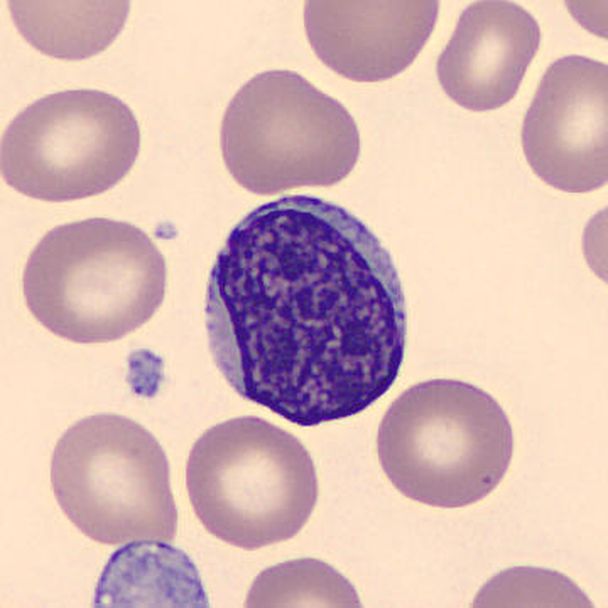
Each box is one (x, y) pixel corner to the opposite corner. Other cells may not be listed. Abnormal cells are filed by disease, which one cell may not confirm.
Microscope photo of a blood film.
Chronic lymphocytic leukemia cell: (199, 196) to (408, 433)